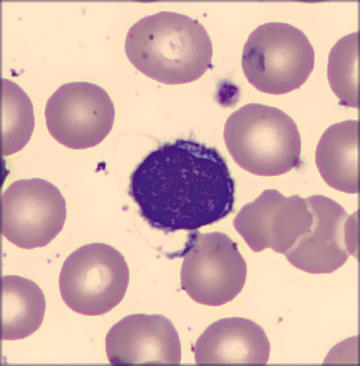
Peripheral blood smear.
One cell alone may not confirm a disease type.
Classified as a large granular lymphocyte.